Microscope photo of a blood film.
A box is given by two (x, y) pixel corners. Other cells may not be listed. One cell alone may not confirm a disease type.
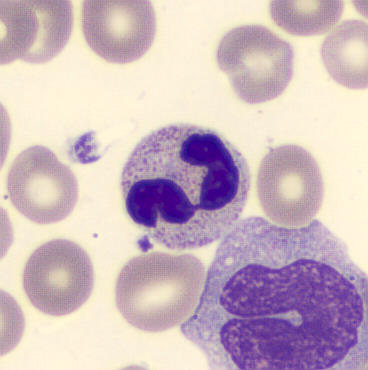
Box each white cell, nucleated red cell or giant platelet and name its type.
Neutrophil: (120, 121)-(253, 251)
Monocyte: (182, 213)-(367, 370)